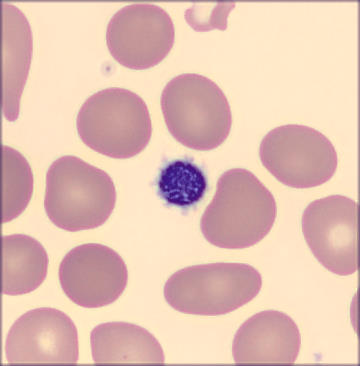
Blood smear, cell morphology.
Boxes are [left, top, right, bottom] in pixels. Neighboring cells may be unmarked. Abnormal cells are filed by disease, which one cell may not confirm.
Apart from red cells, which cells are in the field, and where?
Giant platelet: [157, 149, 214, 222]